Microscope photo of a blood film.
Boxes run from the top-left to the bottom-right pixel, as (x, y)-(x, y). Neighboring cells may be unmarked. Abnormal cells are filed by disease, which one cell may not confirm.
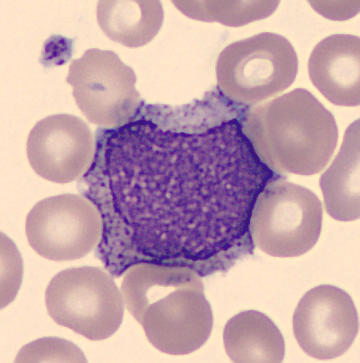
Myelocyte: (79, 87)-(278, 288)